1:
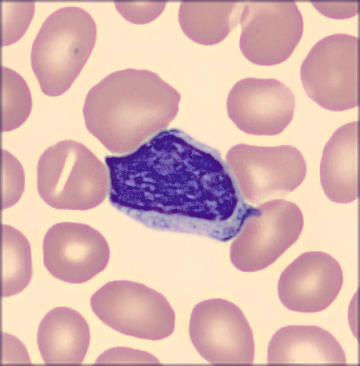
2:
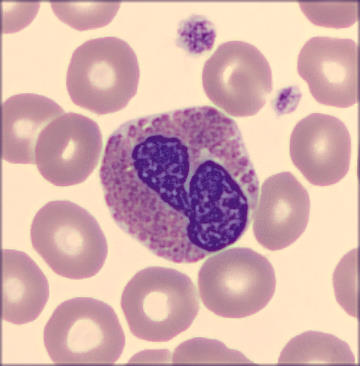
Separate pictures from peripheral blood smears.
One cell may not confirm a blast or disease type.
1: chronic lymphocytic leukemia cell
2: eosinophil